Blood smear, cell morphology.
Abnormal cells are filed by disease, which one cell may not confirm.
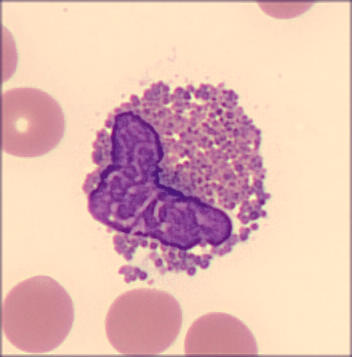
Eosinophil.